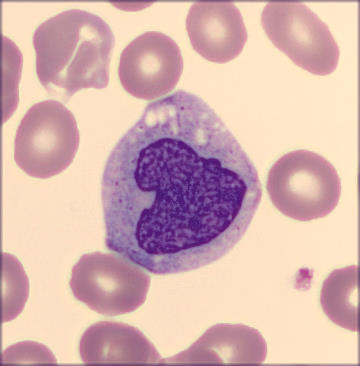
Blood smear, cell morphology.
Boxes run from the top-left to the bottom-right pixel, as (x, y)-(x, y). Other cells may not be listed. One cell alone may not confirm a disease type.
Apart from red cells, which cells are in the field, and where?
Monocyte: (97, 90)-(261, 277)